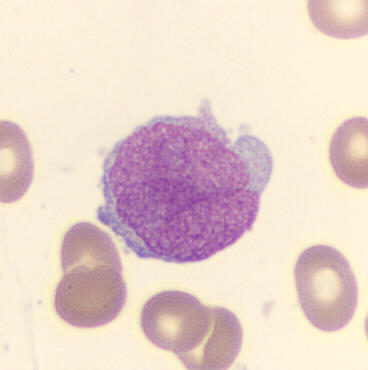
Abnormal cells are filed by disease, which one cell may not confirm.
Microscope photo of a blood film.
The cell is an acute promyelocytic leukemia (AML-M3) cell.